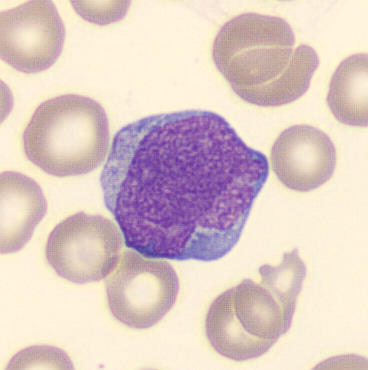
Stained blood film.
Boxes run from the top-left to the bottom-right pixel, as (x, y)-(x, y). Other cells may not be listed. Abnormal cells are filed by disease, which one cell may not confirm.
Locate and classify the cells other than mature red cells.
Myeloblast: (97, 105)-(272, 265)